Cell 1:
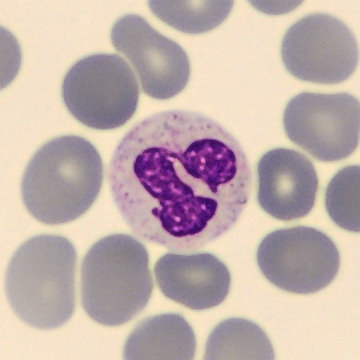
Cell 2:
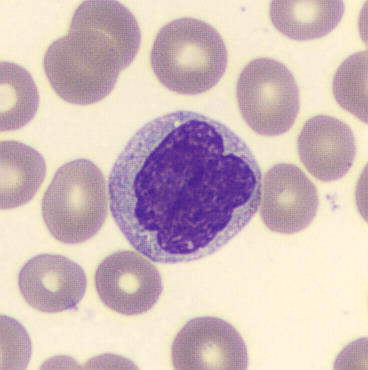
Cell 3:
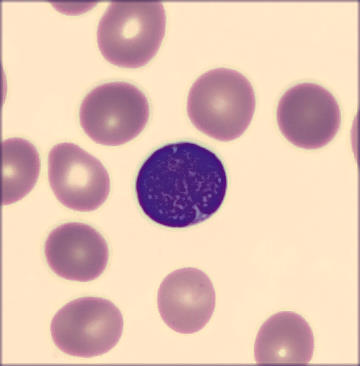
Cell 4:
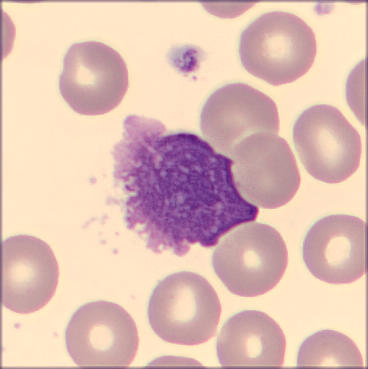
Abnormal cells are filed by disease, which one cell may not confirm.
Stained blood films; one typed cell per picture, not always from one patient.
Cell 1: neutrophil
Cell 2: monocyte
Cell 3: follicular lymphoma cell
Cell 4: lysed cell